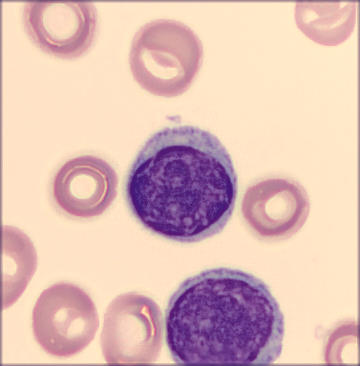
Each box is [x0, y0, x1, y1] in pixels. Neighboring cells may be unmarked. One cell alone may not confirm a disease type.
Stained blood film.
Chronic lymphocytic leukemia cell: [124, 123, 238, 245]
Chronic lymphocytic leukemia cell: [164, 264, 286, 366]